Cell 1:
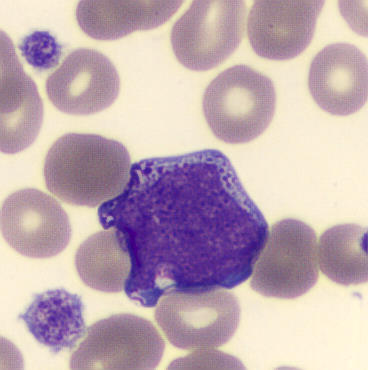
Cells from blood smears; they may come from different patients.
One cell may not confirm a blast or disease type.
Promyelocyte.
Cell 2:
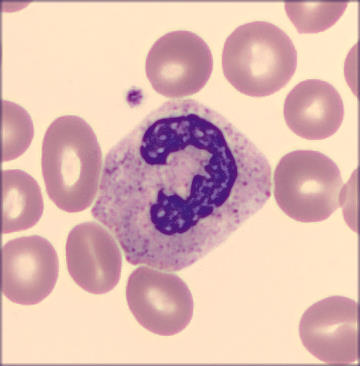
Neutrophil.
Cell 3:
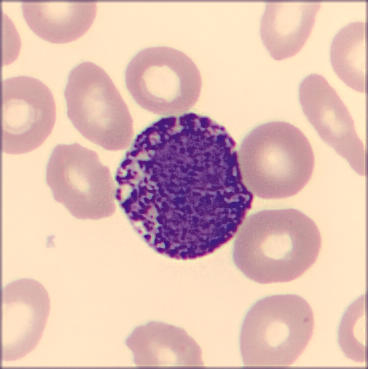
Basophil.
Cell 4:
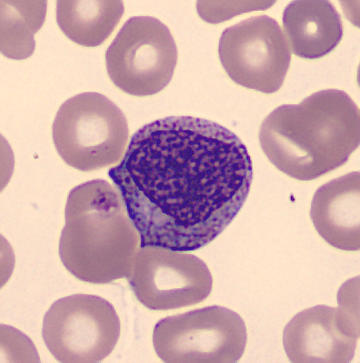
Myelocyte.
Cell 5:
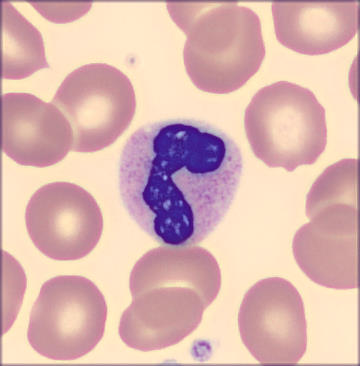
Neutrophil.
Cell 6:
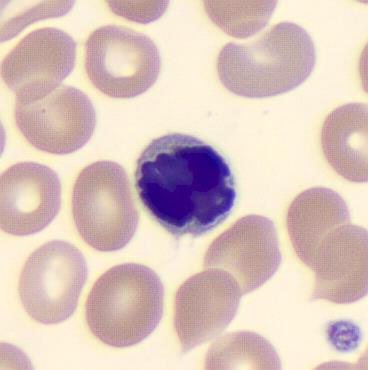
Erythroblast.
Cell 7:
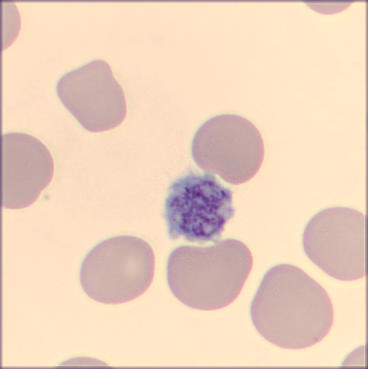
Giant platelet.
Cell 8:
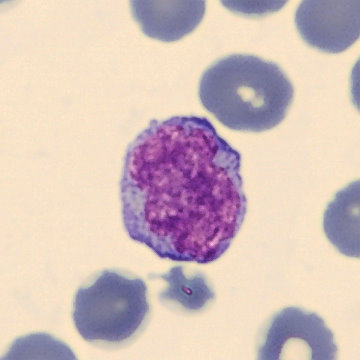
Chronic lymphocytic leukemia cell.